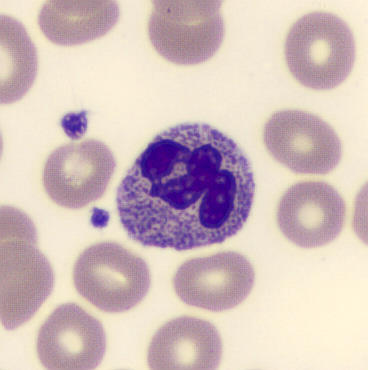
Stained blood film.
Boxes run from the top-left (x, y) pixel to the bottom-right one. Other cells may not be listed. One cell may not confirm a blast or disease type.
(115, 118) to (260, 254): neutrophil